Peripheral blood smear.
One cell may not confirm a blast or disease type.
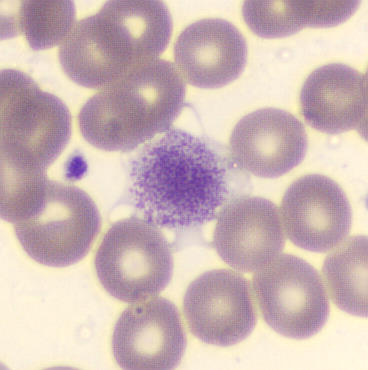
Giant platelet.